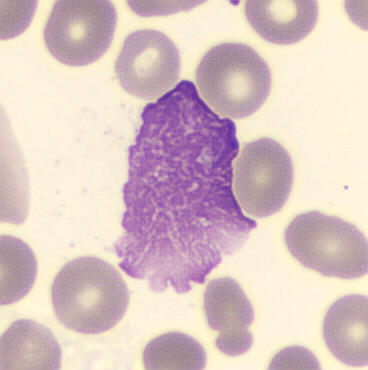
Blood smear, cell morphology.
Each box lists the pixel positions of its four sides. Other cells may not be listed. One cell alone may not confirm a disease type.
Lysed cell: left=112, top=81, right=257, bottom=295